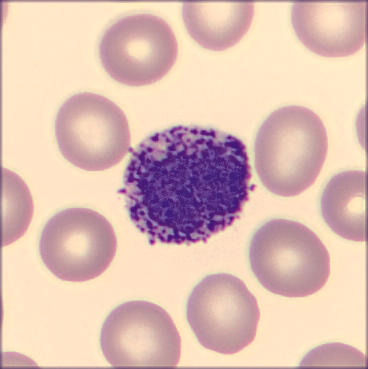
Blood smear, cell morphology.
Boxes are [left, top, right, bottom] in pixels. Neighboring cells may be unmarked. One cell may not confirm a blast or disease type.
[121, 122, 252, 248]: basophil